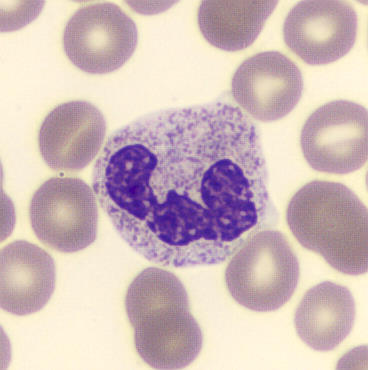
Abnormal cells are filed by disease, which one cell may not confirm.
Microscope photo of a blood film.
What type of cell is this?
The cell is a neutrophil.